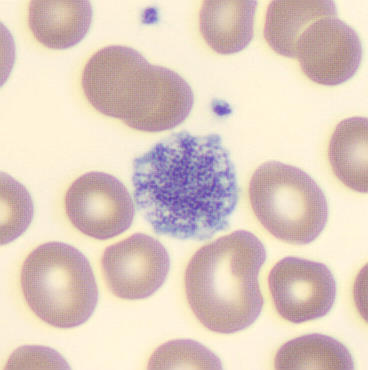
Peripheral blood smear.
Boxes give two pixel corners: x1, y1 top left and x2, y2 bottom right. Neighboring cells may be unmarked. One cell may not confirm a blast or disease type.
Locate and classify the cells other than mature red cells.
Giant platelet: x1=128 y1=125 x2=244 y2=244